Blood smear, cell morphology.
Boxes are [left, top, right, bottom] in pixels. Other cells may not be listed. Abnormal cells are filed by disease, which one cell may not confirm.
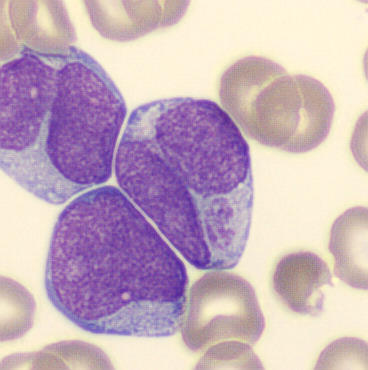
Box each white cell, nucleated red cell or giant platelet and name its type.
Myeloblast: [0, 39, 129, 207]
Myeloblast: [40, 185, 191, 340]
Myeloblast: [113, 91, 255, 274]
3 cells are marked: myeloblast (3).